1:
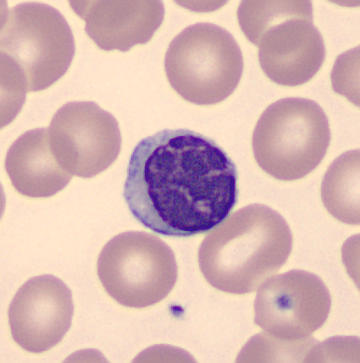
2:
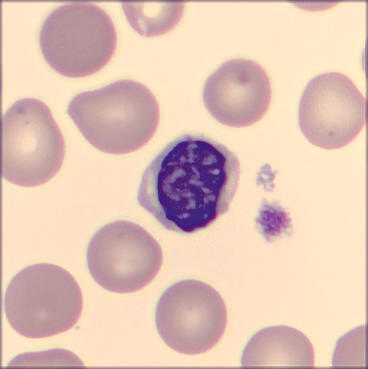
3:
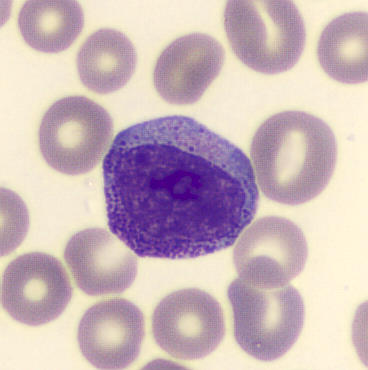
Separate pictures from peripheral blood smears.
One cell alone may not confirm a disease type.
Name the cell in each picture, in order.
1: chronic lymphocytic leukemia cell
2: erythroblast
3: promyelocyte